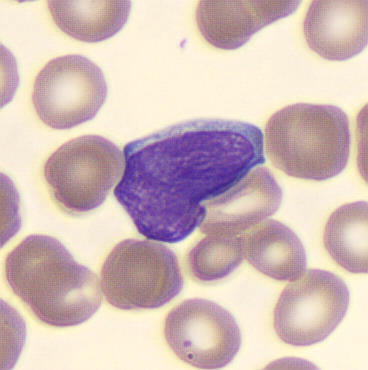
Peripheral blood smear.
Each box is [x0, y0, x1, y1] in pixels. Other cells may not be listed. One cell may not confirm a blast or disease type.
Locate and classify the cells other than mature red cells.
Lymphoblast: [112, 110, 268, 243]